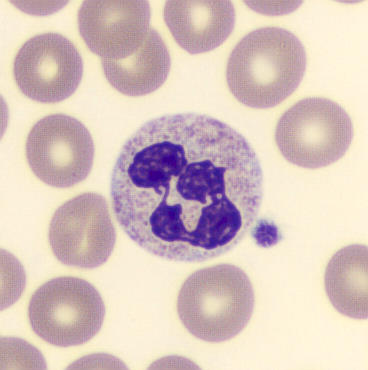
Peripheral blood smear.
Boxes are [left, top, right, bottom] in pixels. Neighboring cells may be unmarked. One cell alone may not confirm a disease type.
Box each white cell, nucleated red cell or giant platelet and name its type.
Neutrophil: [107, 109, 264, 264]